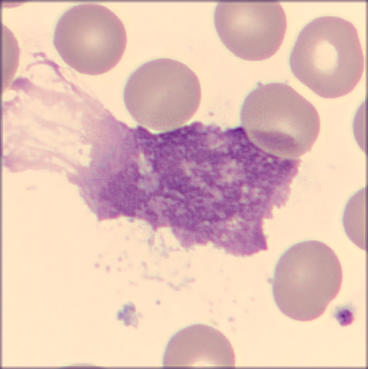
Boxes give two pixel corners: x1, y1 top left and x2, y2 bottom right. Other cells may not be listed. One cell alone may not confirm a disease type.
Peripheral blood smear.
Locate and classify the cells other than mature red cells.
Lysed cell: x1=86 y1=118 x2=300 y2=256